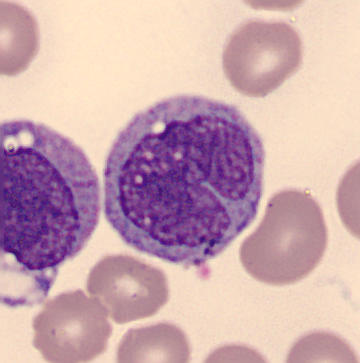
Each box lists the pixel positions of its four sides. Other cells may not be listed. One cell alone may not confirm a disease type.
Stained blood film.
Monoblast: left=101, top=93, right=266, bottom=268